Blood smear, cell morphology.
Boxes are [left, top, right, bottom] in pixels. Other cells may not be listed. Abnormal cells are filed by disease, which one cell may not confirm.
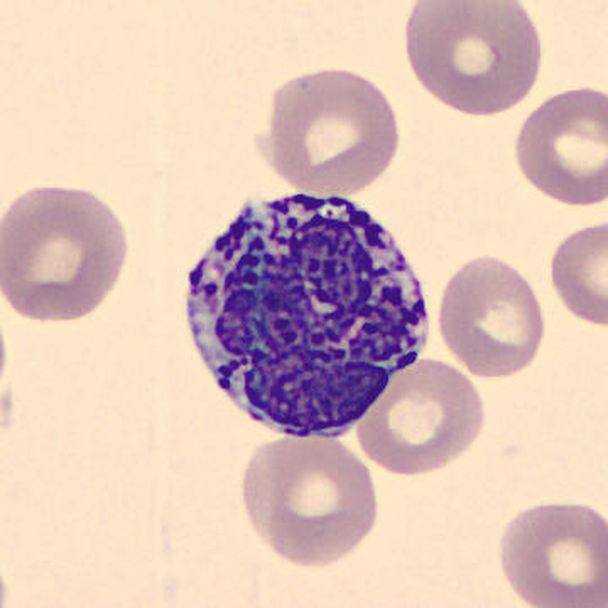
Basophil: [147, 165, 435, 489]